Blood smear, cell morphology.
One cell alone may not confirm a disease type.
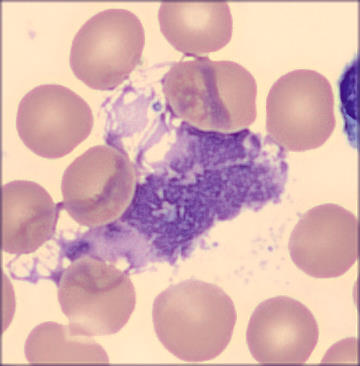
Lysed cell.